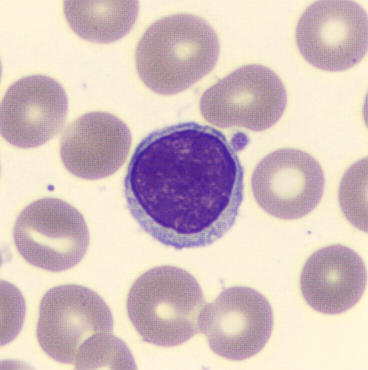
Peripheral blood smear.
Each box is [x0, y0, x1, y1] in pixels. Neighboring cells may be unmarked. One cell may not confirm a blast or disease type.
Chronic lymphocytic leukemia cell: [124, 120, 245, 253]